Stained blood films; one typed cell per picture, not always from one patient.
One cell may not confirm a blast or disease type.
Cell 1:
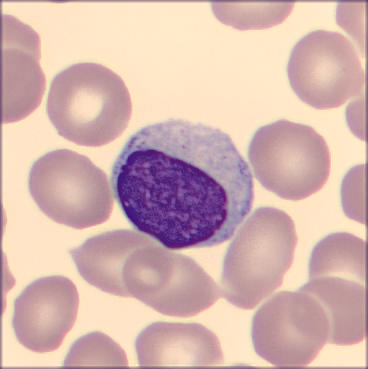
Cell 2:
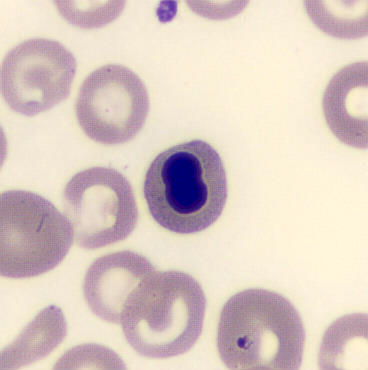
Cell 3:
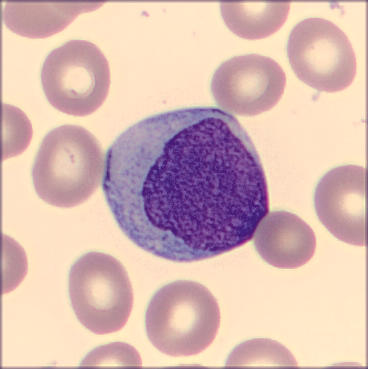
Cell 1: lymphocyte
Cell 2: erythroblast
Cell 3: monoblast